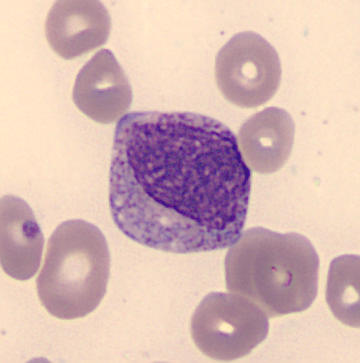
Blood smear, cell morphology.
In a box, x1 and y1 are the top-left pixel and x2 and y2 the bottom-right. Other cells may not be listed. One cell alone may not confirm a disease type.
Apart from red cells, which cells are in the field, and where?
Myelocyte: x1=105 y1=105 x2=253 y2=254